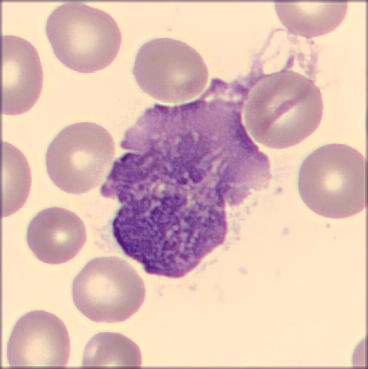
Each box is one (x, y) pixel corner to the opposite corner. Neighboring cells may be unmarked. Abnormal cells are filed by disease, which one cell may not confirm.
Peripheral blood smear.
(99, 99) to (264, 281): lysed cell